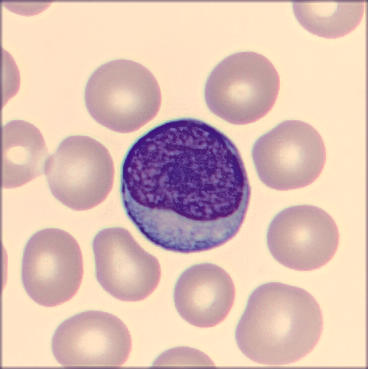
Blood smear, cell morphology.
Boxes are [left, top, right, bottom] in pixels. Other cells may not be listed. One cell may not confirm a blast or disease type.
Chronic lymphocytic leukemia cell: [117, 116, 253, 256]